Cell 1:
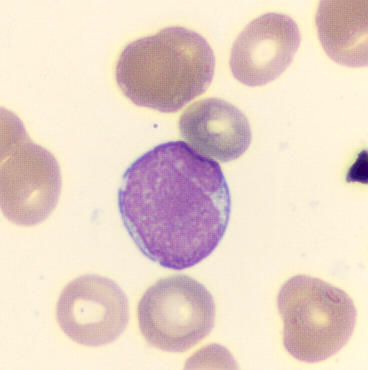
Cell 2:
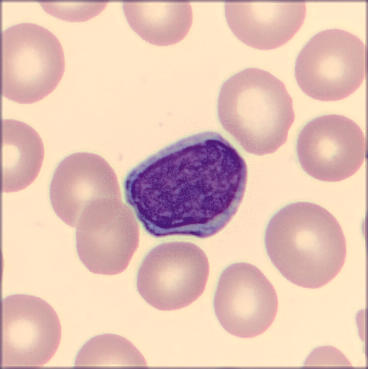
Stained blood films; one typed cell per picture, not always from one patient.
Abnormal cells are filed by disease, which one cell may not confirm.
Cell 1: lymphoblast
Cell 2: lymphocyte